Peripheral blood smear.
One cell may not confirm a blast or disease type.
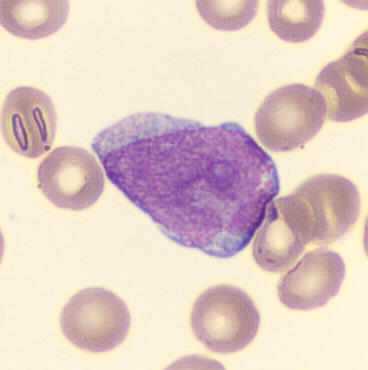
The cell is an acute promyelocytic leukemia (AML-M3) cell.